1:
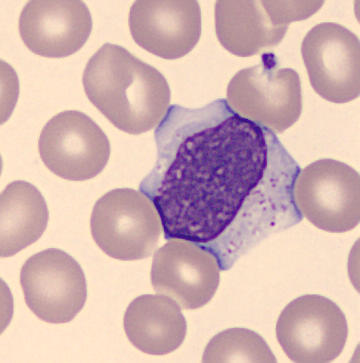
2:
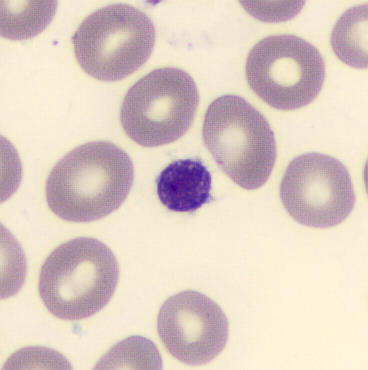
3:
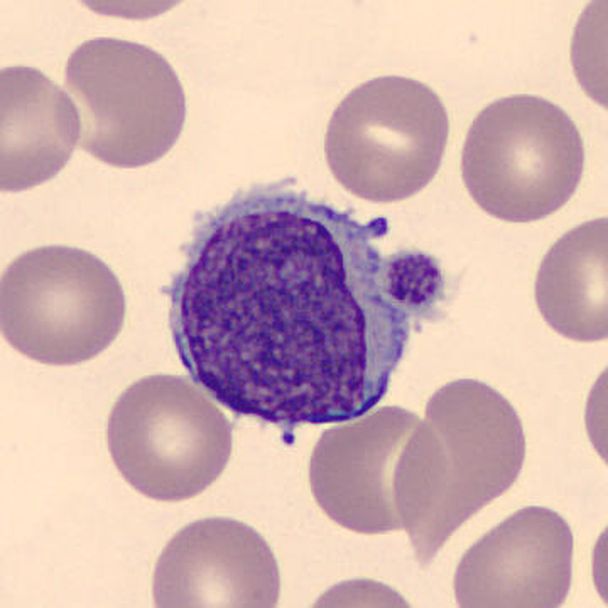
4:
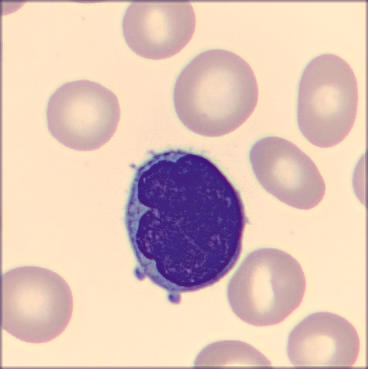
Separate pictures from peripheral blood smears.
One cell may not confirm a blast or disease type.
1: large granular lymphocyte
2: giant platelet
3: marginal zone lymphoma cell
4: Sézary cell